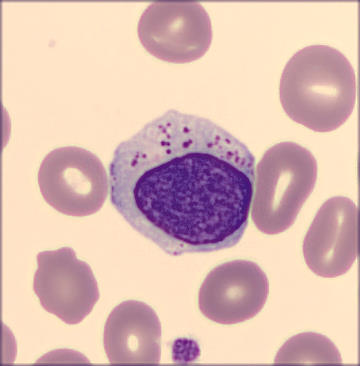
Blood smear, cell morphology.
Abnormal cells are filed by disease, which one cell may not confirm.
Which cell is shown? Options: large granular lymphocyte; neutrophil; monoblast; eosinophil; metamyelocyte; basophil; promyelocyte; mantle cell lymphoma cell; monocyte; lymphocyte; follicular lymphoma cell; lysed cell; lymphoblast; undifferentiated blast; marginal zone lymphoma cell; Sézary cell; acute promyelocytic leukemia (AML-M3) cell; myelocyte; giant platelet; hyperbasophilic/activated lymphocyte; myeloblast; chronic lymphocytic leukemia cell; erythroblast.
Large granular lymphocyte.